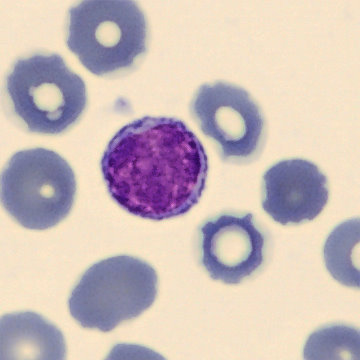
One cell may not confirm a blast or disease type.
Blood smear, cell morphology.
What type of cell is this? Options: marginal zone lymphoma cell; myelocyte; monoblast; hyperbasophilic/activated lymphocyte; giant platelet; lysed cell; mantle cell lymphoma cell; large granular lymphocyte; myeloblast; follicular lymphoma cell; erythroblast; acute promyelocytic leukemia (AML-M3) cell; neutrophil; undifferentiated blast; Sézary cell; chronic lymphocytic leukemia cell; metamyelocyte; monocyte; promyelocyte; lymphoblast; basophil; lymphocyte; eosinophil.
This is a chronic lymphocytic leukemia cell.